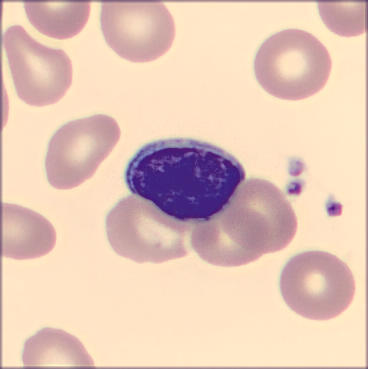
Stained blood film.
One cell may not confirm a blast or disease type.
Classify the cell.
The cell is a chronic lymphocytic leukemia cell.